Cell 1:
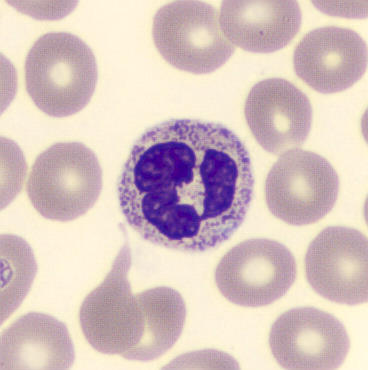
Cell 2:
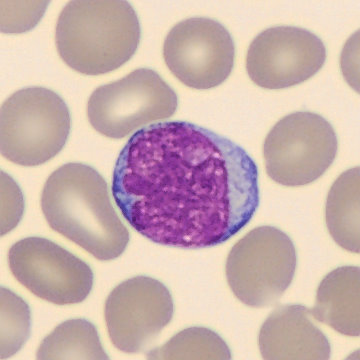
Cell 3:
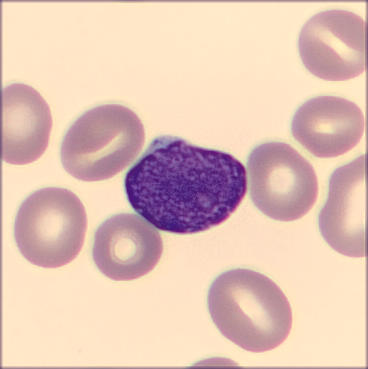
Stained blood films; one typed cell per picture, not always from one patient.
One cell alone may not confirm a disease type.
Cell 1: neutrophil
Cell 2: chronic lymphocytic leukemia cell
Cell 3: lymphoblast